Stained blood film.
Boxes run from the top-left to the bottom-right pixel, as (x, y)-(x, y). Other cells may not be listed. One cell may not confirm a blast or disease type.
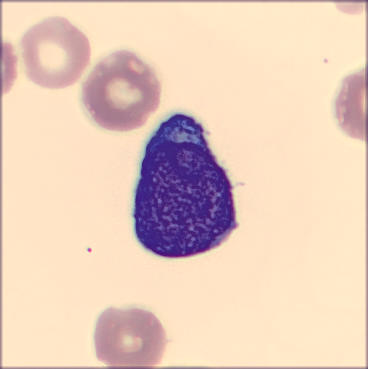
Lymphoblast: (129, 108)-(237, 258)